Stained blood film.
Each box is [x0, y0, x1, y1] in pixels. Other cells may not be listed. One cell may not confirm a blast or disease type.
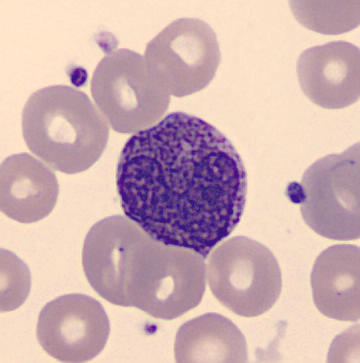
Metamyelocyte: [113, 110, 249, 257]